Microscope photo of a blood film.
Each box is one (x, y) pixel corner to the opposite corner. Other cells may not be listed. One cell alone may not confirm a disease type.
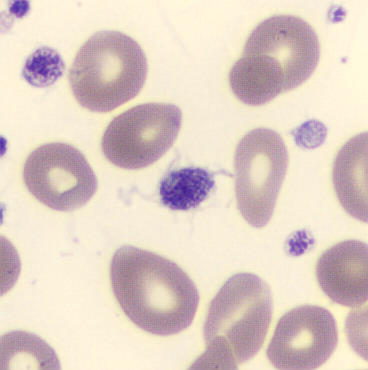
Giant platelet: (149, 140) to (224, 212)